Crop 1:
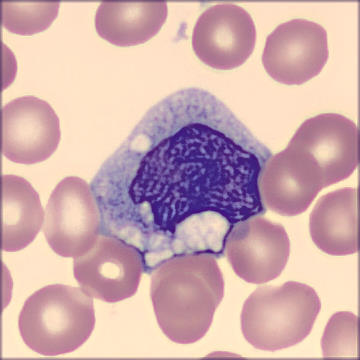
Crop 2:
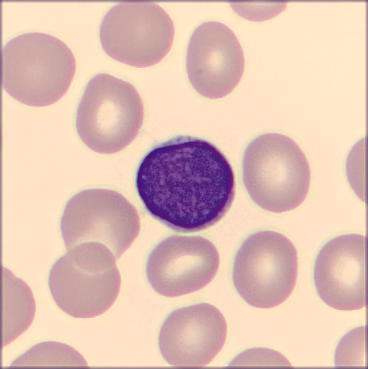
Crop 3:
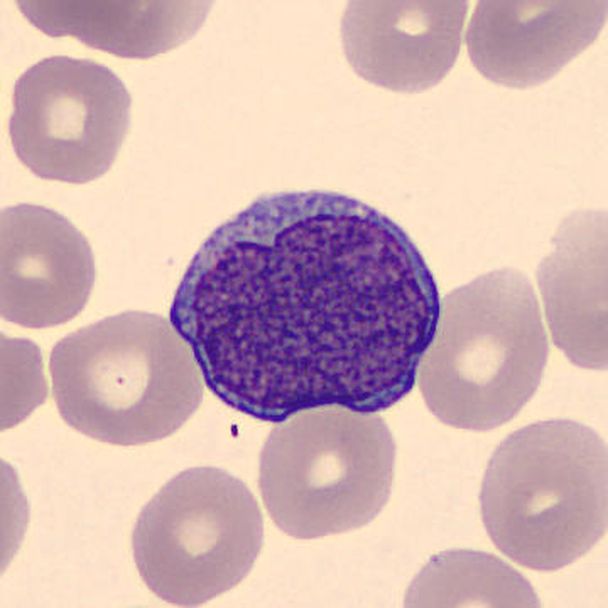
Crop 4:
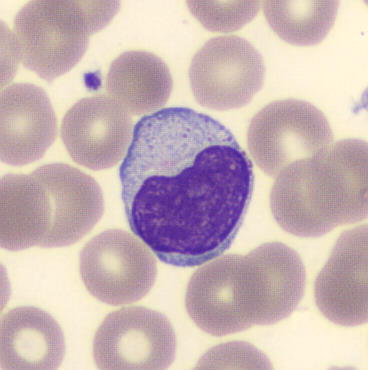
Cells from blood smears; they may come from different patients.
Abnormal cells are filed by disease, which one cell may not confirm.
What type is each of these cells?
Crop 1: monocyte
Crop 2: chronic lymphocytic leukemia cell
Crop 3: myeloblast
Crop 4: hyperbasophilic/activated lymphocyte